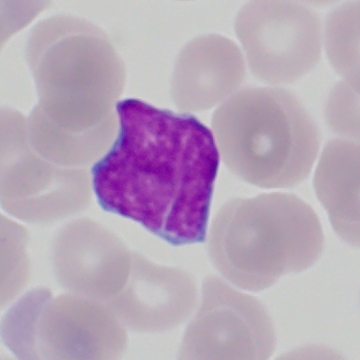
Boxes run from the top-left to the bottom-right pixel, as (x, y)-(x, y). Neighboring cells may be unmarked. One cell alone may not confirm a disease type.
Peripheral blood smear.
Follicular lymphoma cell: (88, 96)-(222, 247)